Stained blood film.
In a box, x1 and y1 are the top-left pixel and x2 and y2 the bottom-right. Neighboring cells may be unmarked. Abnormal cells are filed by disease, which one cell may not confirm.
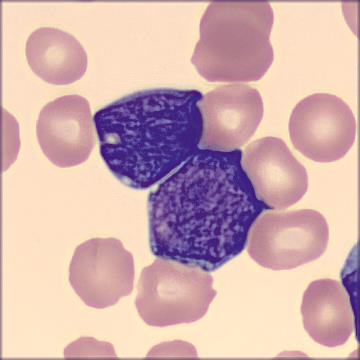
Lymphoblast: x1=93 y1=84 x2=204 y2=190
Lymphoblast: x1=147 y1=150 x2=259 y2=272